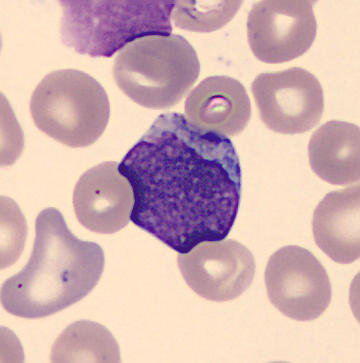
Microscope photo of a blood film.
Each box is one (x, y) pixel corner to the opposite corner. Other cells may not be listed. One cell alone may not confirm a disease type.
Myeloblast: (118, 112) to (246, 255)